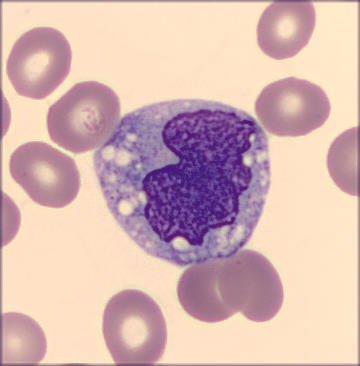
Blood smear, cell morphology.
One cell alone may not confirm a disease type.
The cell is a monocyte.